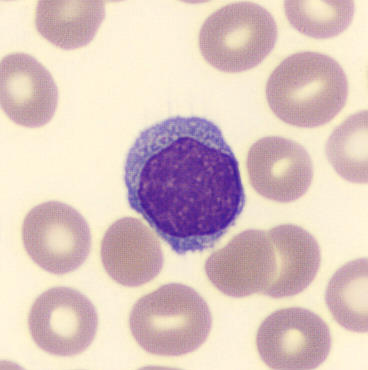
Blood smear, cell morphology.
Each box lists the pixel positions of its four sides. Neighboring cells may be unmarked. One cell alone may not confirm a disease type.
Hyperbasophilic/activated lymphocyte: left=123, top=111, right=245, bottom=256